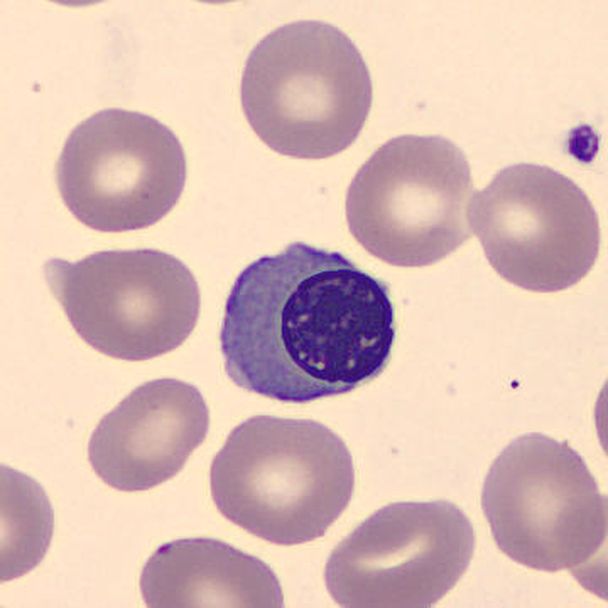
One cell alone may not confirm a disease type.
Stained blood film.
Erythroblast.